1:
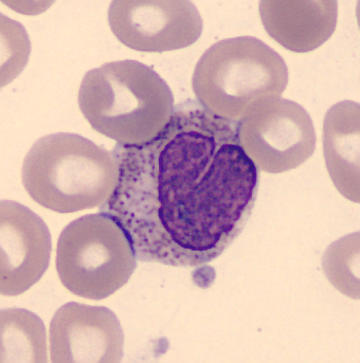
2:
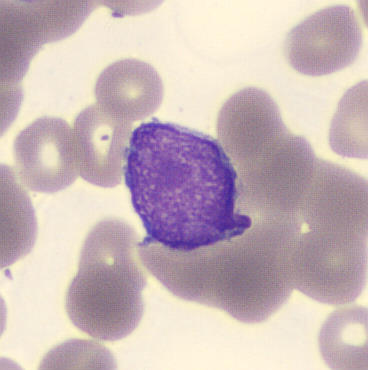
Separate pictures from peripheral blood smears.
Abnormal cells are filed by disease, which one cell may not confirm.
1: metamyelocyte
2: undifferentiated blast